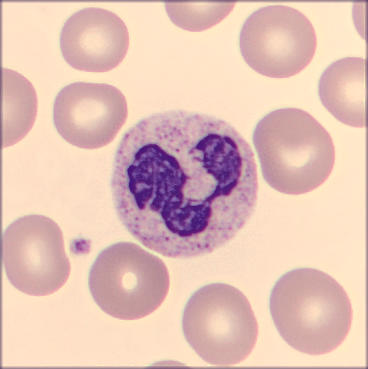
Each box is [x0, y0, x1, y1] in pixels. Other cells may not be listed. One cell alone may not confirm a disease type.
Blood smear, cell morphology.
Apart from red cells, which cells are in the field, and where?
Neutrophil: [110, 106, 258, 258]